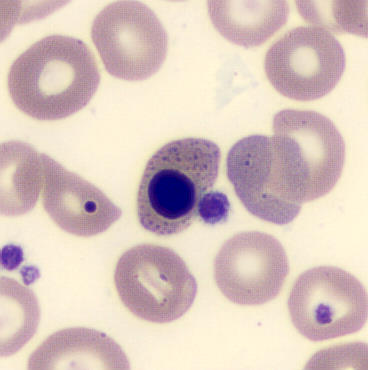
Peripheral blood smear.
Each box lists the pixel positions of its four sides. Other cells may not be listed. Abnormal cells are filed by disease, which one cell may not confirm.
Erythroblast: left=134, top=136, right=222, bottom=236